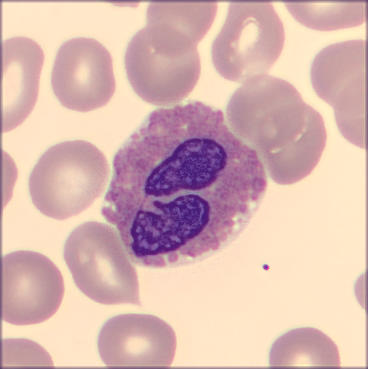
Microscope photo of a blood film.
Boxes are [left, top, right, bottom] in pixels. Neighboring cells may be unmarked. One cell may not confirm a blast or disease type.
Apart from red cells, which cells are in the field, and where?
Eosinophil: [100, 101, 266, 269]